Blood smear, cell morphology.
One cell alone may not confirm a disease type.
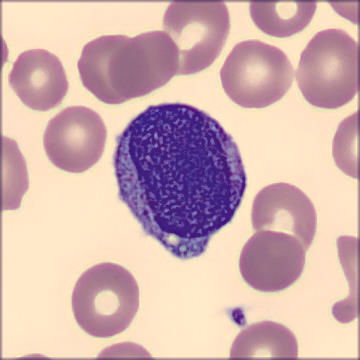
Cell type: acute promyelocytic leukemia (AML-M3) cell.